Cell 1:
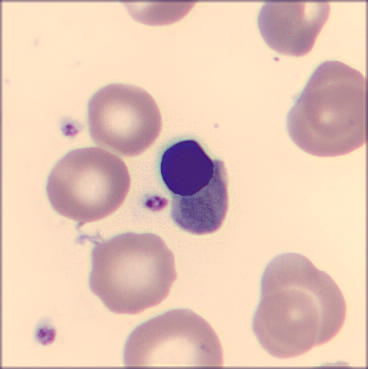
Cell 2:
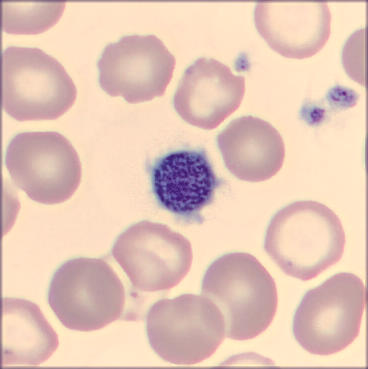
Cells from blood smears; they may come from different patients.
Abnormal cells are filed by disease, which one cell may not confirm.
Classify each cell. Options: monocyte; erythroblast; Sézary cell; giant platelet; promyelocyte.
Cell 1: erythroblast
Cell 2: giant platelet